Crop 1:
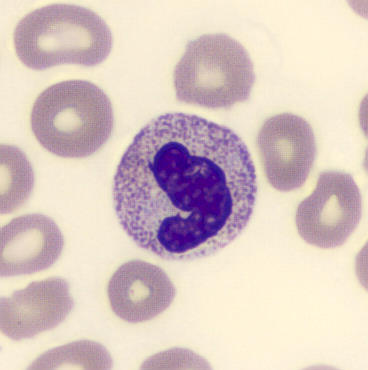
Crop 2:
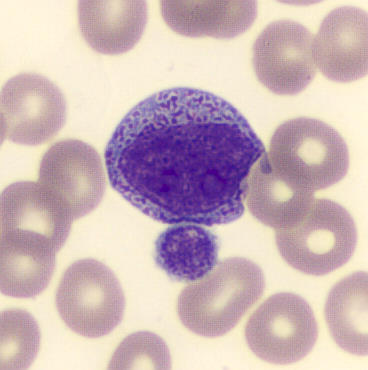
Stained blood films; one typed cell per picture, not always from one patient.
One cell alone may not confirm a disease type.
Crop 1: neutrophil
Crop 2: promyelocyte